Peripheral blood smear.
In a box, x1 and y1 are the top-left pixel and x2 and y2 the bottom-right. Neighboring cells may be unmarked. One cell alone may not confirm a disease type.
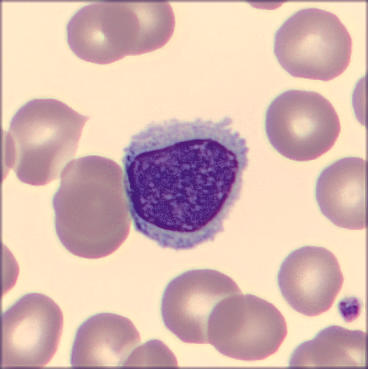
Lymphocyte: x1=121 y1=116 x2=249 y2=250